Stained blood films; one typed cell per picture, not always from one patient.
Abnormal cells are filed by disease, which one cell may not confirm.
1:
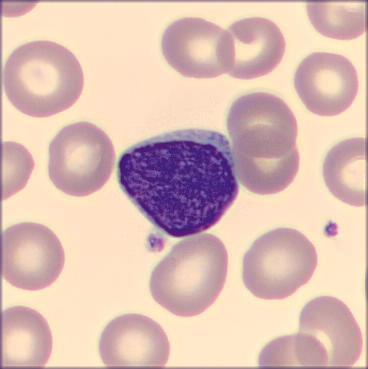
Chronic lymphocytic leukemia cell.
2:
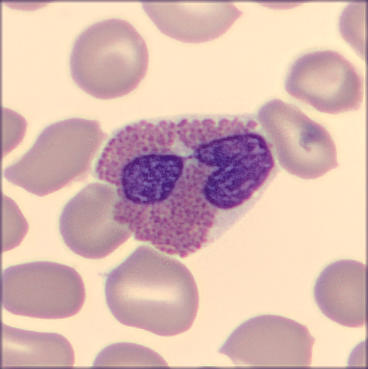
Eosinophil.
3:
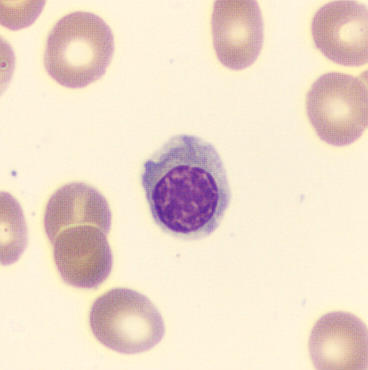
Erythroblast.
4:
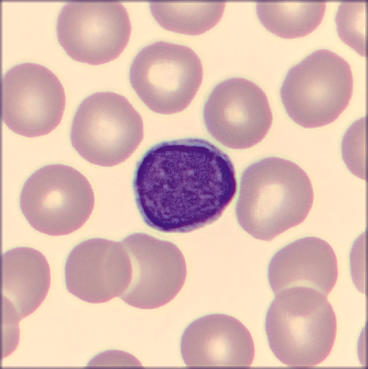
Chronic lymphocytic leukemia cell.
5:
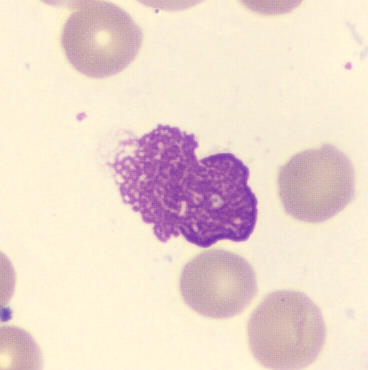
Lysed cell.
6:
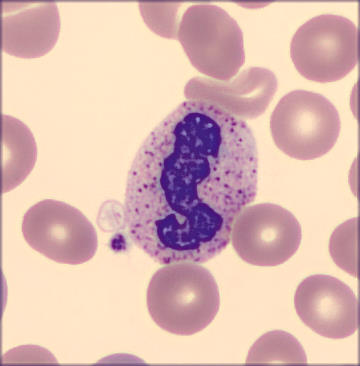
Neutrophil.
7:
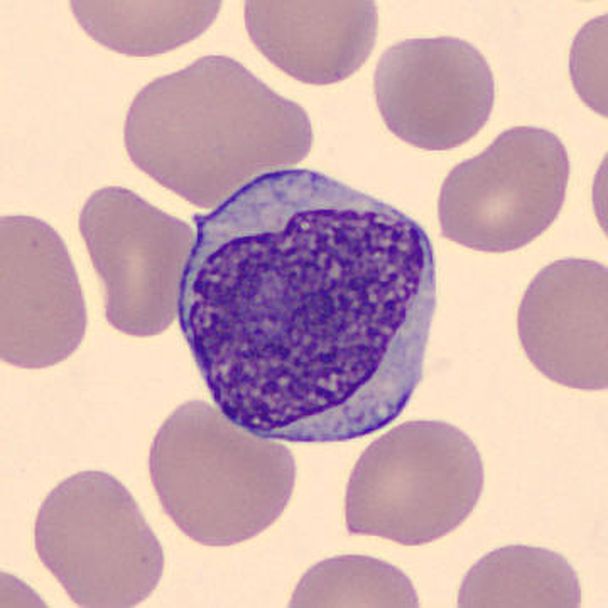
Hyperbasophilic/activated lymphocyte.
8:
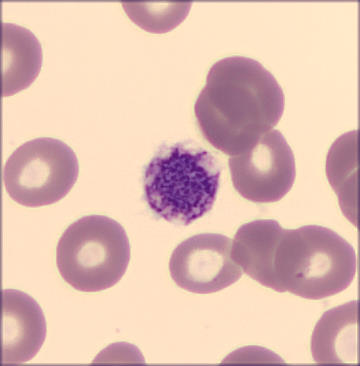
Giant platelet.